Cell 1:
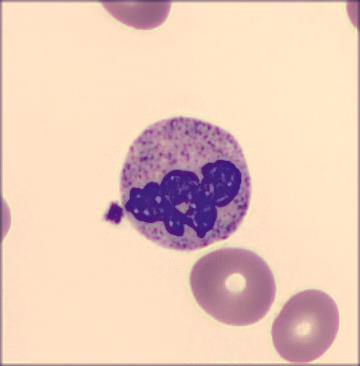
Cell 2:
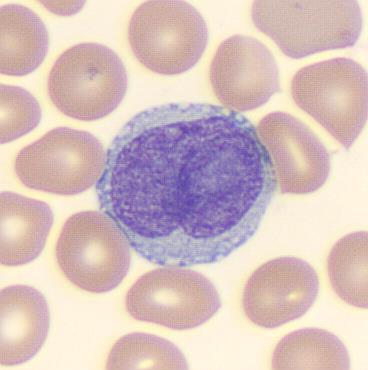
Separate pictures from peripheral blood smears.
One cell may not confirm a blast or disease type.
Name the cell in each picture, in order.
Cell 1: neutrophil
Cell 2: mantle cell lymphoma cell